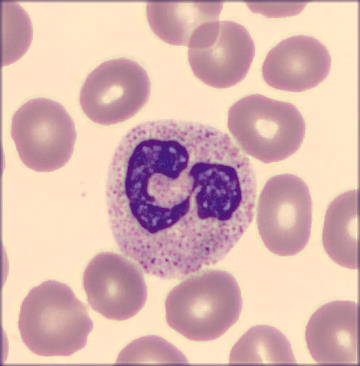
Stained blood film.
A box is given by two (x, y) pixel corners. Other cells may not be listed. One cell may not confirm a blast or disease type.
Neutrophil: (103, 116)-(256, 279)